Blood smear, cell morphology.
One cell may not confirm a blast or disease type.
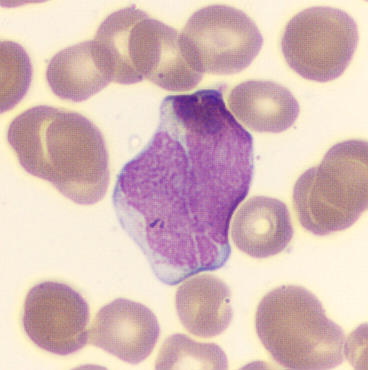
Classified as an acute promyelocytic leukemia (AML-M3) cell.